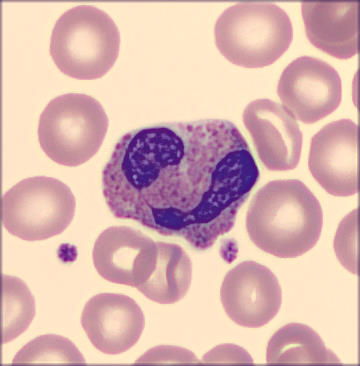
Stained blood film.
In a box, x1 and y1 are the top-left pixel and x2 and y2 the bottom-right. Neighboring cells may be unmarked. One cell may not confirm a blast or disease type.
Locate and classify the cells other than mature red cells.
Eosinophil: x1=101 y1=116 x2=256 y2=247